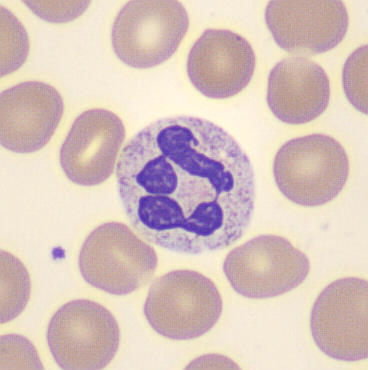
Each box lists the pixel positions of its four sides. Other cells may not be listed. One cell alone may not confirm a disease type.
Microscope photo of a blood film.
left=114, top=111, right=258, bottom=258: neutrophil